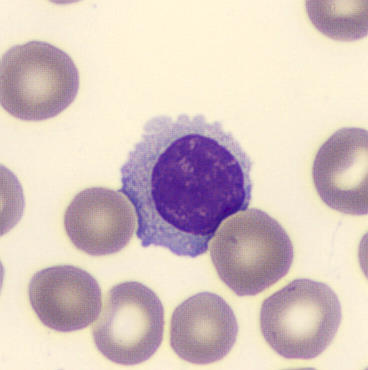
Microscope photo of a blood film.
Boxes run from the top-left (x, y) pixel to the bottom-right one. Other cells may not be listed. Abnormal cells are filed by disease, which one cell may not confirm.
Lymphocyte: (119, 112) to (255, 260)